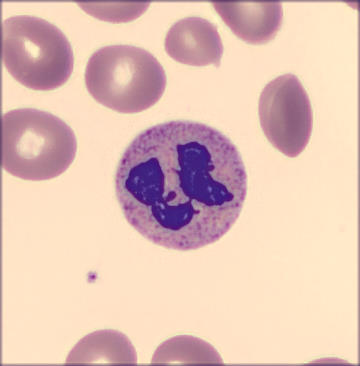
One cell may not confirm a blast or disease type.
Peripheral blood smear.
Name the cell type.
Neutrophil.